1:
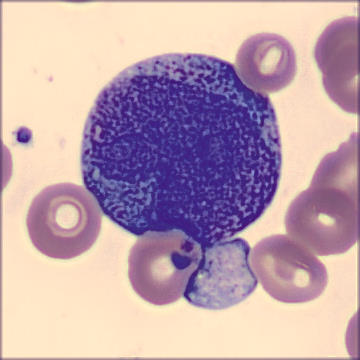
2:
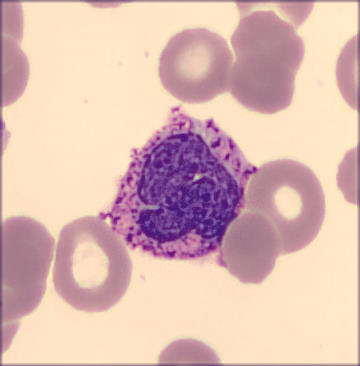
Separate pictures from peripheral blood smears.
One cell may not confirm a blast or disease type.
1: acute promyelocytic leukemia (AML-M3) cell
2: basophil